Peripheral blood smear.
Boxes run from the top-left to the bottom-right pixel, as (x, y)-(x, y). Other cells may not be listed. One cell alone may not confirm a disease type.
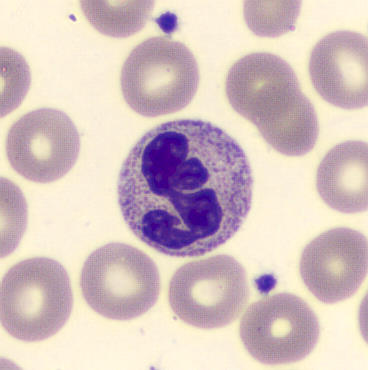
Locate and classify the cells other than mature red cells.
Neutrophil: (113, 116)-(257, 261)